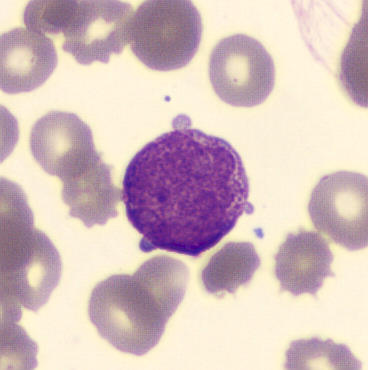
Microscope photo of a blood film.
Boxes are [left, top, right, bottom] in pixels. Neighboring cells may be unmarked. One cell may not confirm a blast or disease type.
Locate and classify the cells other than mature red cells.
Acute promyelocytic leukemia (AML-M3) cell: [120, 119, 253, 258]